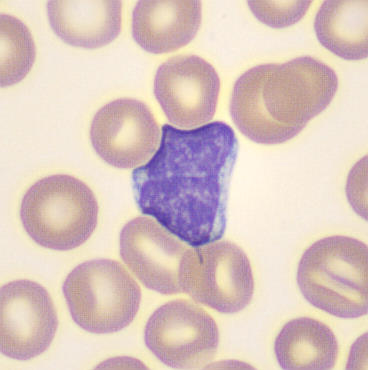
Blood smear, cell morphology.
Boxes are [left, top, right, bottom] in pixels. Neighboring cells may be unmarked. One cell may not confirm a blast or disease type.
Chronic lymphocytic leukemia cell: [130, 115, 243, 251]